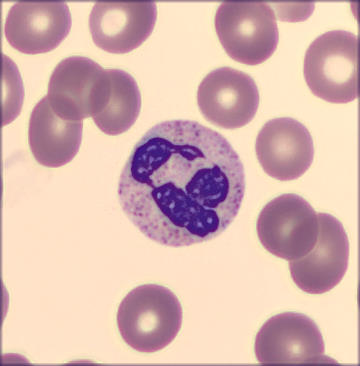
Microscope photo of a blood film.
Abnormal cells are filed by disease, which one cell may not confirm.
Neutrophil.